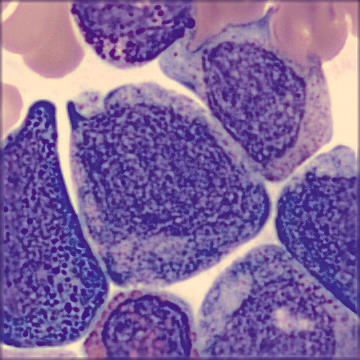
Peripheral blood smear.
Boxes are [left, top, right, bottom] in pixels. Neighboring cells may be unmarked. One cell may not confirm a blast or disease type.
Myeloblast: [0, 88, 91, 353]
Promyelocyte: [70, 84, 268, 286]
Myelocyte: [179, 26, 312, 159]
3 cells are marked: myeloblast (1), promyelocyte (1) and myelocyte (1).